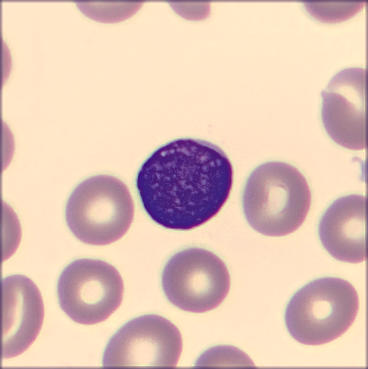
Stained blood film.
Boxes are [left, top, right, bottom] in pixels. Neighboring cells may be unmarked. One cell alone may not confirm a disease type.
[134, 135, 233, 232]: lymphoblast